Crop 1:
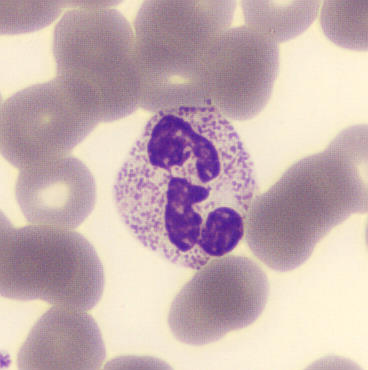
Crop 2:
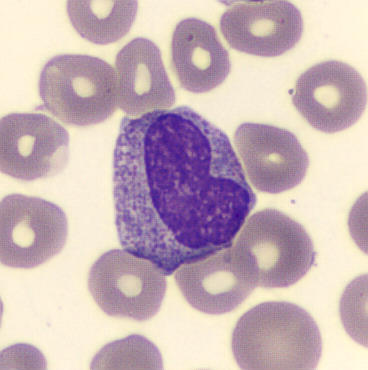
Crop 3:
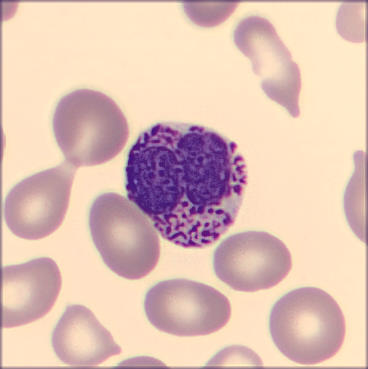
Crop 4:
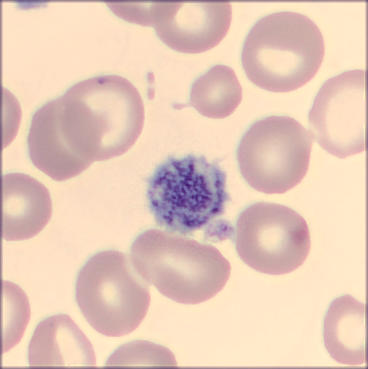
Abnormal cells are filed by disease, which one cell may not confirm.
Separate pictures from peripheral blood smears.
Crop 1: neutrophil
Crop 2: metamyelocyte
Crop 3: basophil
Crop 4: giant platelet